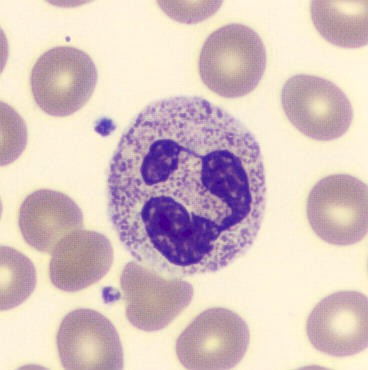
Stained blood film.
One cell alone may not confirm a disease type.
Neutrophil.